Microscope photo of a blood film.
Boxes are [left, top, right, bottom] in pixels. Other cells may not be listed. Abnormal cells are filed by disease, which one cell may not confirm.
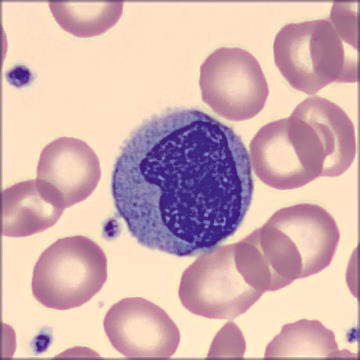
[110, 106, 254, 258]: monocyte